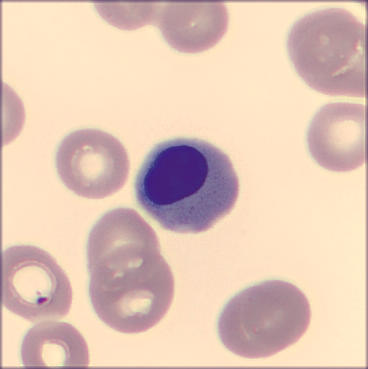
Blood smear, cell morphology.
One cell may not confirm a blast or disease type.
Classified as an erythroblast.